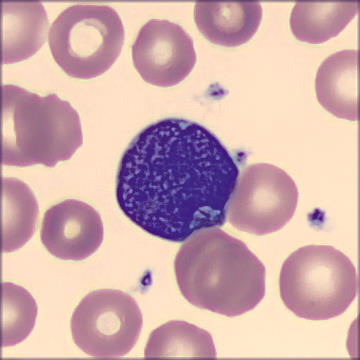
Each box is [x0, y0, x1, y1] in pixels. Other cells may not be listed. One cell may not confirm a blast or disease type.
Peripheral blood smear.
Undifferentiated blast: [113, 115, 240, 243]